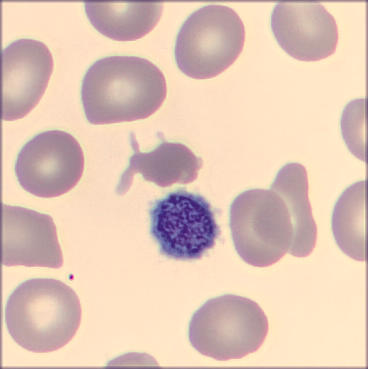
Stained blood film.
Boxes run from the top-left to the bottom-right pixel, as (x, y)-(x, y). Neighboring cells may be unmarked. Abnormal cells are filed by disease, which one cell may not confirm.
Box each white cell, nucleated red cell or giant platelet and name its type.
Giant platelet: (143, 187)-(221, 262)